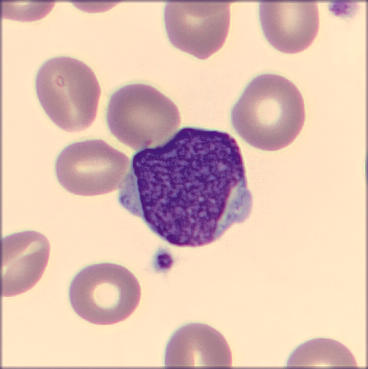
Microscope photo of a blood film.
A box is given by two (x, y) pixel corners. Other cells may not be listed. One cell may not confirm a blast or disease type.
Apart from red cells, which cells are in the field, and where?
Lymphoblast: (121, 124)-(253, 249)